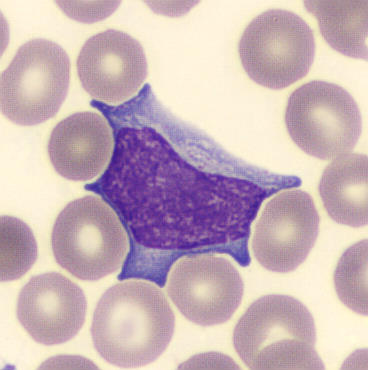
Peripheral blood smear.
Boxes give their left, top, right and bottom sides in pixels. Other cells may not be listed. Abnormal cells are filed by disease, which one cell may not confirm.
Hyperbasophilic/activated lymphocyte: left=87, top=84, right=289, bottom=285